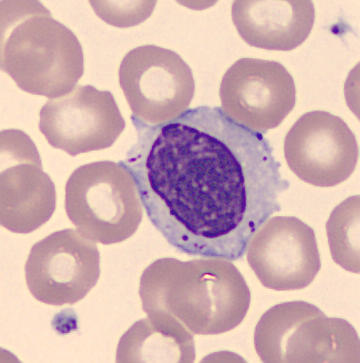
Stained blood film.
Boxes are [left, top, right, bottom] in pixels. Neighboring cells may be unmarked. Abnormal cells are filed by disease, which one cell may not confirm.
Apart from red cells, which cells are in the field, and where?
Large granular lymphocyte: [126, 105, 281, 260]